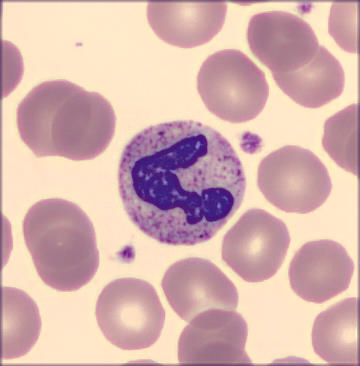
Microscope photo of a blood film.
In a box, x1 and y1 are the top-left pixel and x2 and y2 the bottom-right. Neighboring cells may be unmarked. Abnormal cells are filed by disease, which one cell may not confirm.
Neutrophil: x1=116 y1=117 x2=246 y2=246